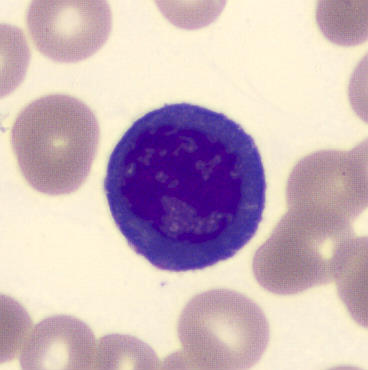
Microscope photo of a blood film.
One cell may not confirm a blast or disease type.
Cell type: hyperbasophilic/activated lymphocyte.